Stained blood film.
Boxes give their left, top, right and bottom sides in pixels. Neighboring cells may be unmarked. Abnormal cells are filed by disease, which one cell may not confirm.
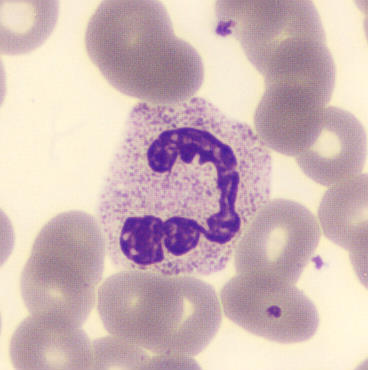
Neutrophil: left=94, top=93, right=272, bottom=280